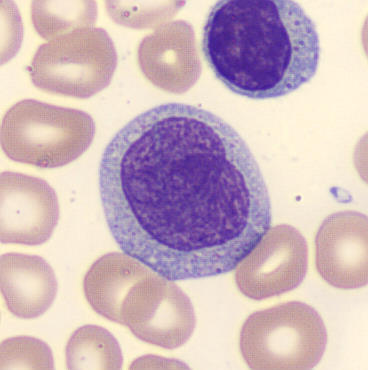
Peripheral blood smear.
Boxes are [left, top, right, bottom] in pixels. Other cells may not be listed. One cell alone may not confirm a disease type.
Monoblast: [93, 98, 275, 280]
Lymphocyte: [200, 5, 331, 97]